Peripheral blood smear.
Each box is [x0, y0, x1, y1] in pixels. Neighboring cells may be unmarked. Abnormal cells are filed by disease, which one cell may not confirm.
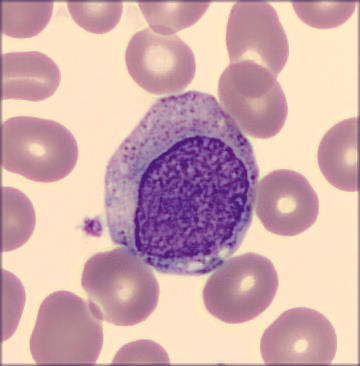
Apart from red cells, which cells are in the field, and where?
Myelocyte: [102, 90, 260, 277]